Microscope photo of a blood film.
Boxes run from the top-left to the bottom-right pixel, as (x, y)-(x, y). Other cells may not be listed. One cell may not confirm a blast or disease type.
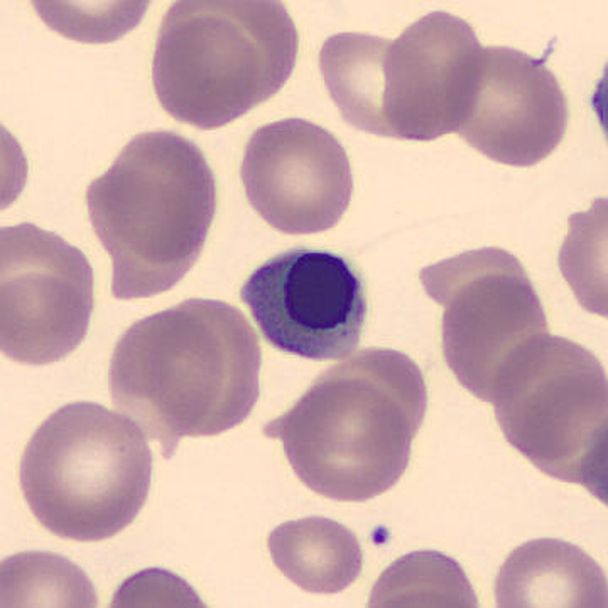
Erythroblast: (240, 243)-(371, 361)